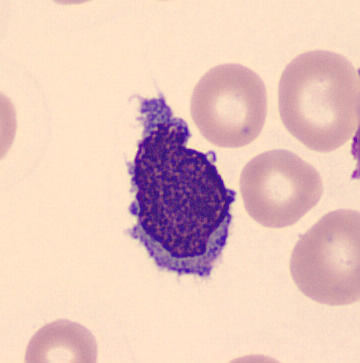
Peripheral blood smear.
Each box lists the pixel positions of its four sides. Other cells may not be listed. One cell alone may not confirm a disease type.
left=125, top=99, right=234, bottom=278: marginal zone lymphoma cell